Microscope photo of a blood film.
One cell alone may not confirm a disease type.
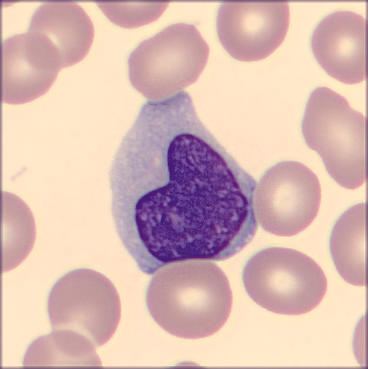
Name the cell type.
This is a hyperbasophilic/activated lymphocyte.